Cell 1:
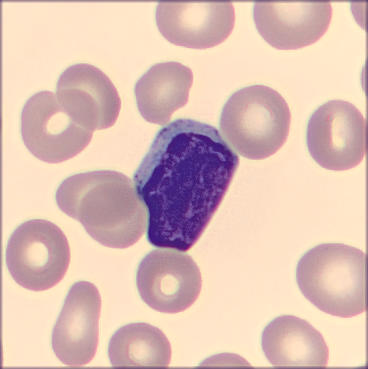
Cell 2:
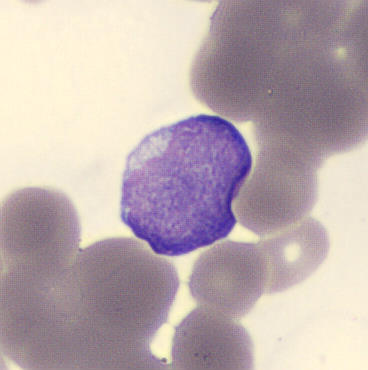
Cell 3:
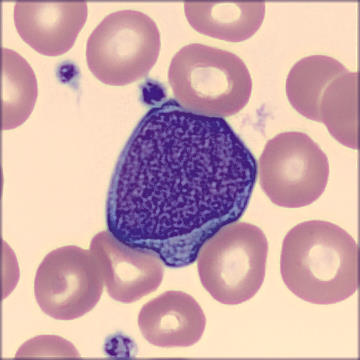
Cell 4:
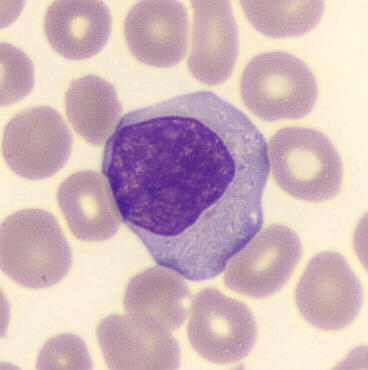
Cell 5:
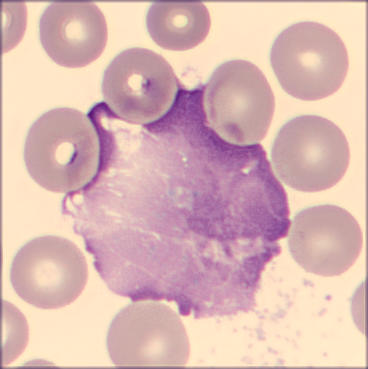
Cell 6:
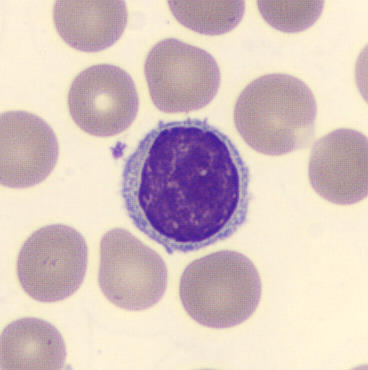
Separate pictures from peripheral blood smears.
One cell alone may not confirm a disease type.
Cell 1: chronic lymphocytic leukemia cell
Cell 2: undifferentiated blast
Cell 3: myeloblast
Cell 4: hyperbasophilic/activated lymphocyte
Cell 5: lysed cell
Cell 6: chronic lymphocytic leukemia cell